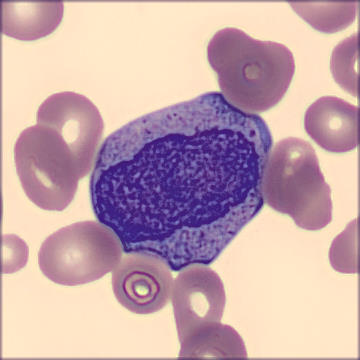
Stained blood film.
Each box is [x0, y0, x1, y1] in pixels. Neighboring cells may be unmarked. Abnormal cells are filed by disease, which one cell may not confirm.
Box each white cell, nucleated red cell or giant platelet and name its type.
Acute promyelocytic leukemia (AML-M3) cell: [87, 90, 276, 273]